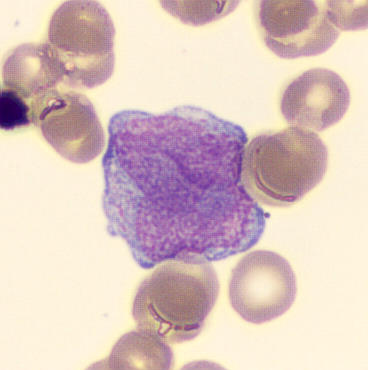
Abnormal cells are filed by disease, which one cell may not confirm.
Stained blood film.
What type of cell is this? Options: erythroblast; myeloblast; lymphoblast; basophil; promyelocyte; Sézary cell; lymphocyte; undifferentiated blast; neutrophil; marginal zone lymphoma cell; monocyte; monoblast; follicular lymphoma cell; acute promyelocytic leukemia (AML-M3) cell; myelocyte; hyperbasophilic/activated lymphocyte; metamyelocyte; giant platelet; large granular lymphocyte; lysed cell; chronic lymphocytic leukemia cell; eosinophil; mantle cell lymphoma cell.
This is an acute promyelocytic leukemia (AML-M3) cell.